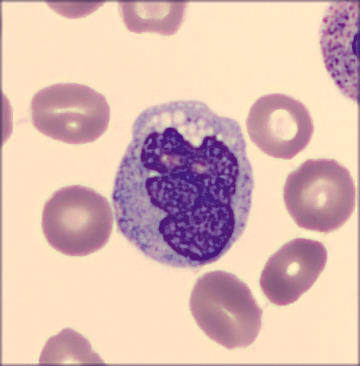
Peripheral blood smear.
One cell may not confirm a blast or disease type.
Monocyte.